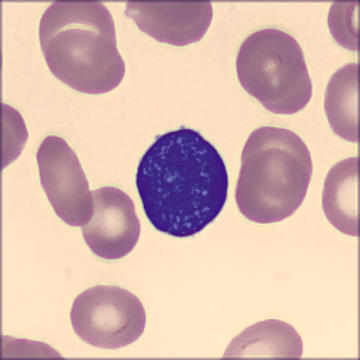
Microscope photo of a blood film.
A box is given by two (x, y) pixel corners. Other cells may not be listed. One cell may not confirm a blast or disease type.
Undifferentiated blast: (134, 124)-(230, 237)